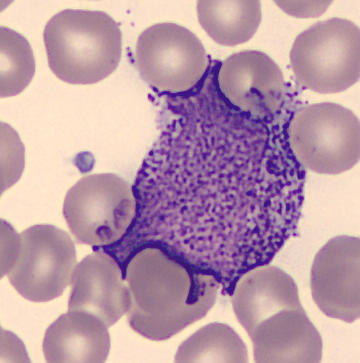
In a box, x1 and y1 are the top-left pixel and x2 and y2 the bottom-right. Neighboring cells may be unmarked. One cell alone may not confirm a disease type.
Microscope photo of a blood film.
Promyelocyte: x1=98 y1=45 x2=275 y2=304